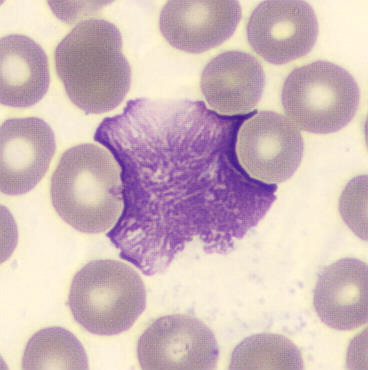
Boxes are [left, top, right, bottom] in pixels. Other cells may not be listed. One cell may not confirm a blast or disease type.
Blood smear, cell morphology.
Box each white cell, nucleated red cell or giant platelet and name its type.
Lysed cell: [96, 95, 274, 279]